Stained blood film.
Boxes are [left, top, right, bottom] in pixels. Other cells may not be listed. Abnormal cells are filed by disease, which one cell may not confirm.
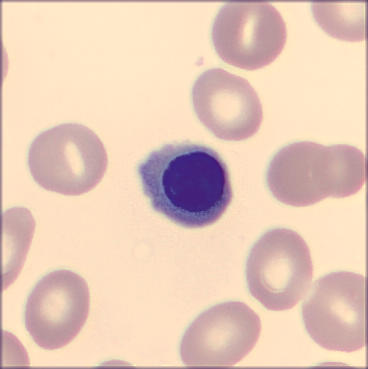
Erythroblast: [136, 140, 234, 228]